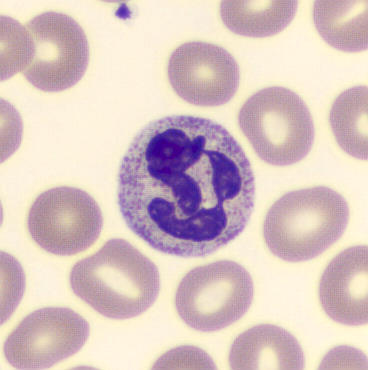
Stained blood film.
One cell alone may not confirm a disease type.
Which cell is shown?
Neutrophil.